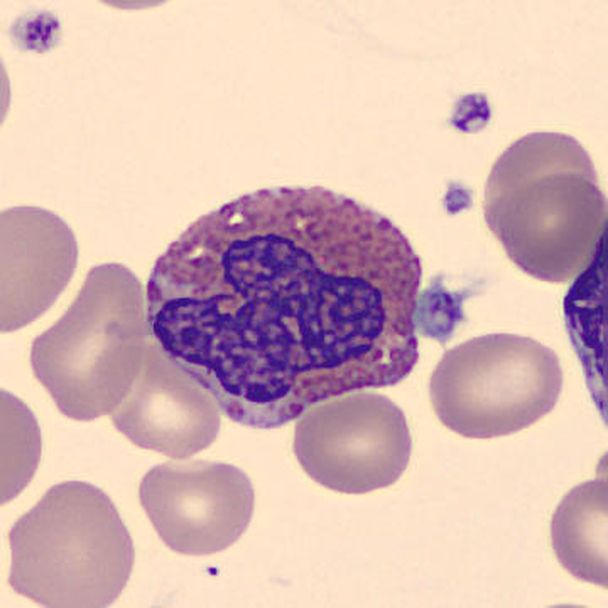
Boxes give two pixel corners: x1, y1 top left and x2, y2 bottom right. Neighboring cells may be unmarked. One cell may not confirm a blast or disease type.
Microscope photo of a blood film.
Eosinophil: x1=145 y1=180 x2=421 y2=431